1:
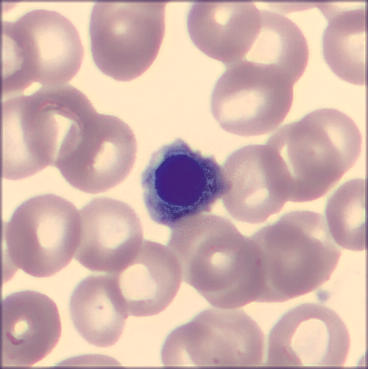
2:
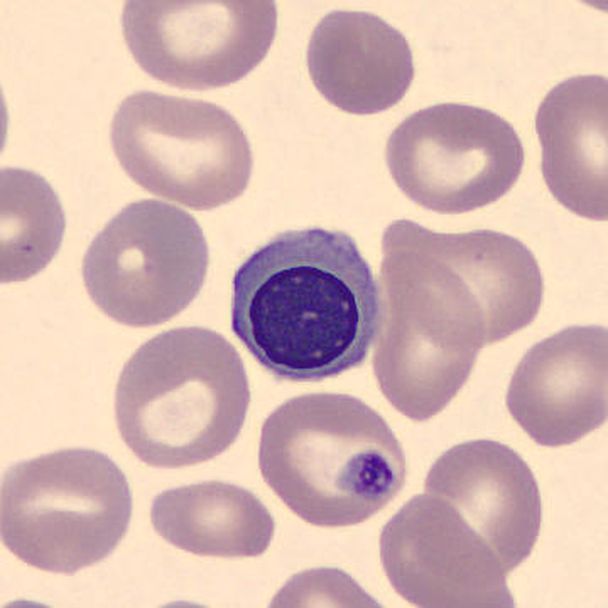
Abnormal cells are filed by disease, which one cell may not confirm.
Separate pictures from peripheral blood smears.
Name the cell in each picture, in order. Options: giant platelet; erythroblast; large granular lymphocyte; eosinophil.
1: erythroblast
2: erythroblast